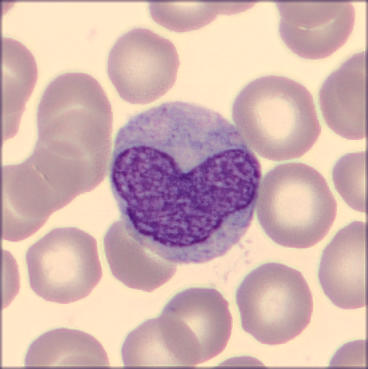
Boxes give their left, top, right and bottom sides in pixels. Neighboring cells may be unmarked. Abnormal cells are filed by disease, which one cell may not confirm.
Peripheral blood smear.
left=108, top=100, right=262, bottom=264: monocyte